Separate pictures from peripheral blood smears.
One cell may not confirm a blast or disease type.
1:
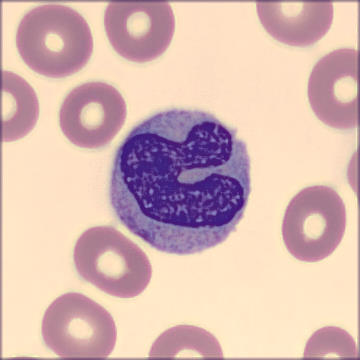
Monocyte.
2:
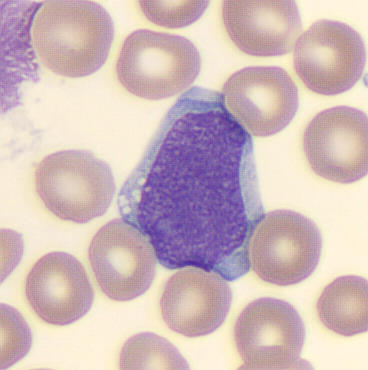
Mantle cell lymphoma cell.
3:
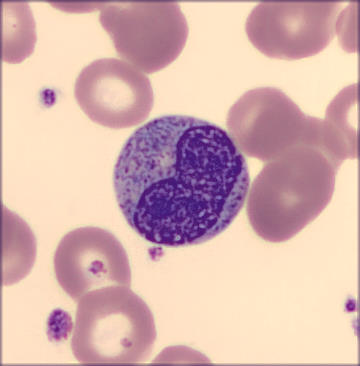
Metamyelocyte.
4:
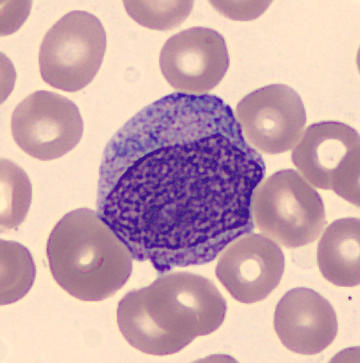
Promyelocyte.
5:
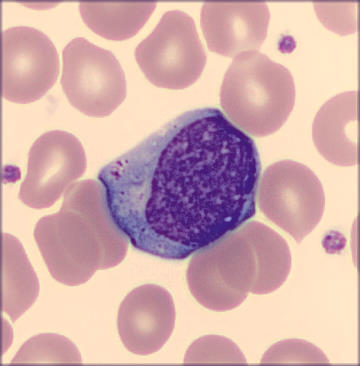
Hyperbasophilic/activated lymphocyte.
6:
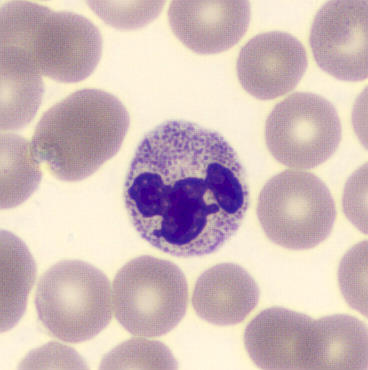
Neutrophil.